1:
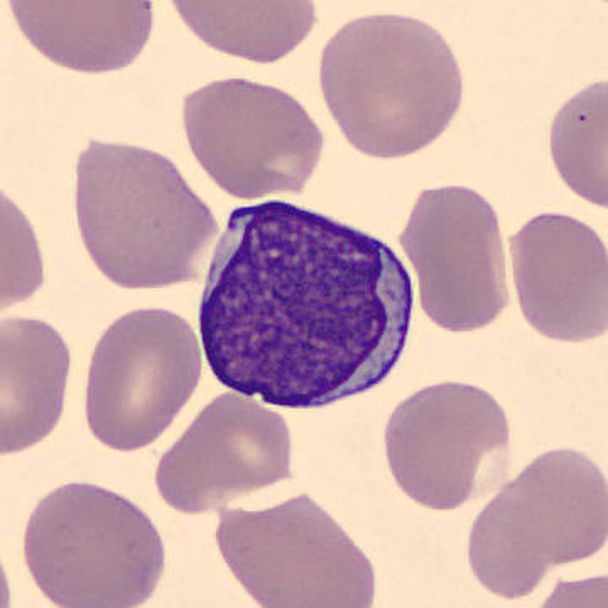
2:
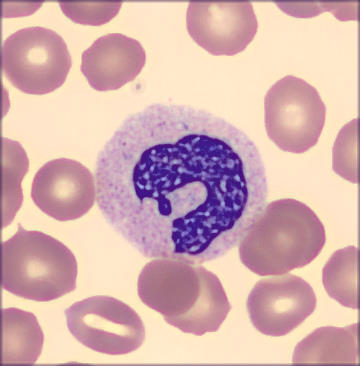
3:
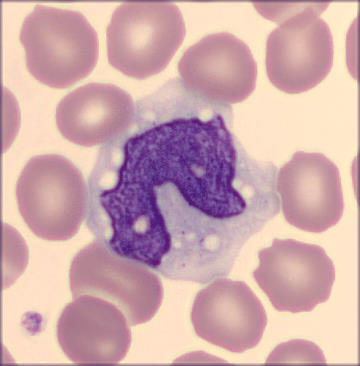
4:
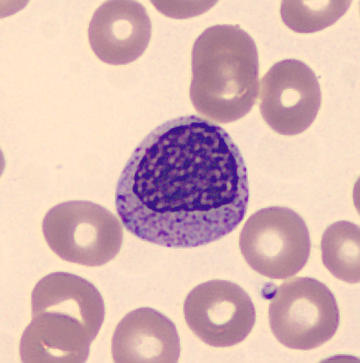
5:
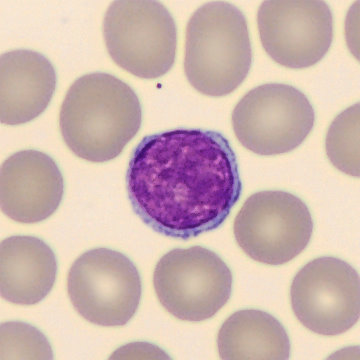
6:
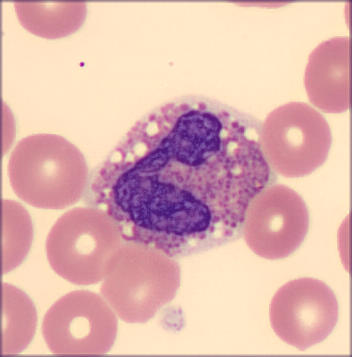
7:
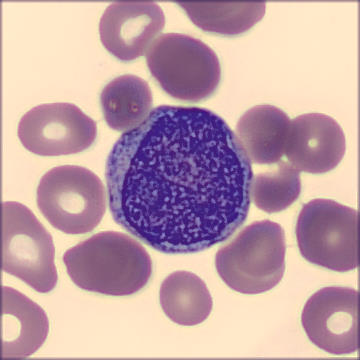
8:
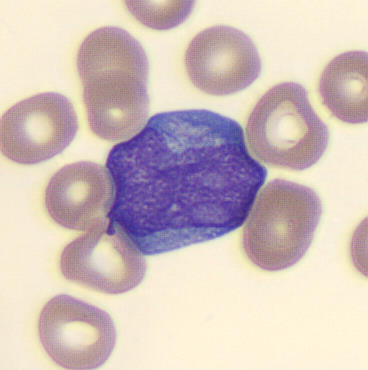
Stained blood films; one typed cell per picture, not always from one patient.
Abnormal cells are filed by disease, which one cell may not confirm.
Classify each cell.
1: marginal zone lymphoma cell
2: neutrophil
3: monocyte
4: myelocyte
5: chronic lymphocytic leukemia cell
6: eosinophil
7: acute promyelocytic leukemia (AML-M3) cell
8: myeloblast